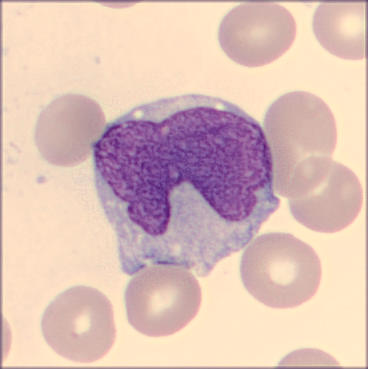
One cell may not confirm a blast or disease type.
Stained blood film.
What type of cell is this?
This is a monoblast.